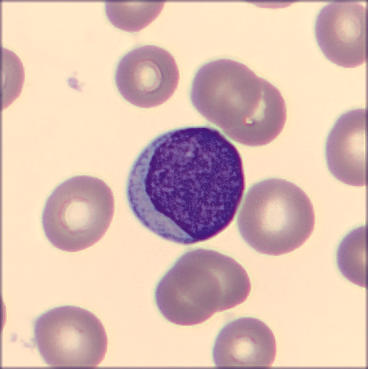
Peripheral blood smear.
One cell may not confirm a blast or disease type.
The cell is a lymphocyte.